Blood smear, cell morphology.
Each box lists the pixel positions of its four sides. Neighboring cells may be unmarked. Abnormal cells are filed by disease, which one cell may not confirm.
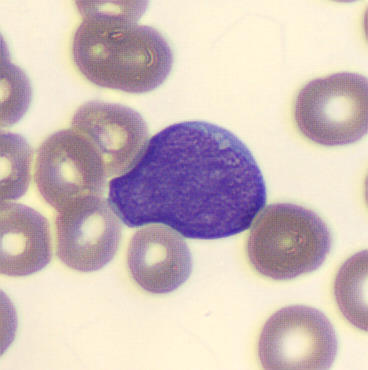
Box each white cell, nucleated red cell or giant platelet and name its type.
Myeloblast: left=106, top=115, right=271, bottom=242